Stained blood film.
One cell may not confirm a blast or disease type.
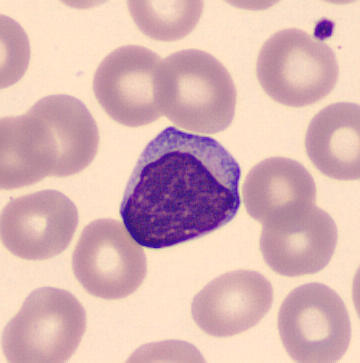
This is a chronic lymphocytic leukemia cell.